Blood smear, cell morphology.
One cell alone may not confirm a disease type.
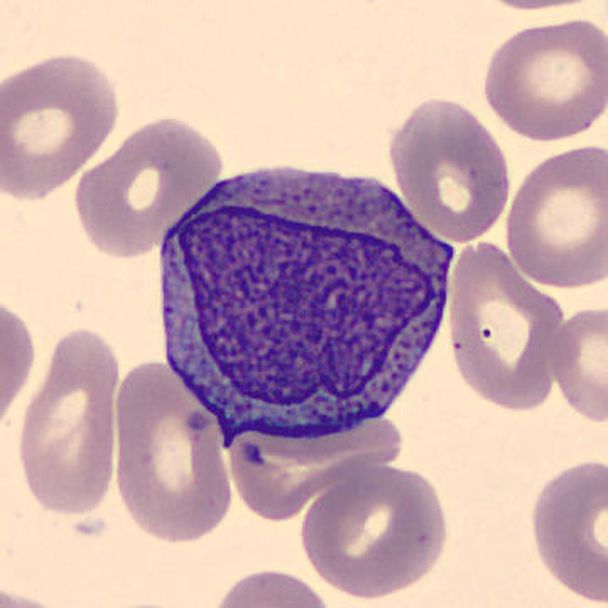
This is a large granular lymphocyte.